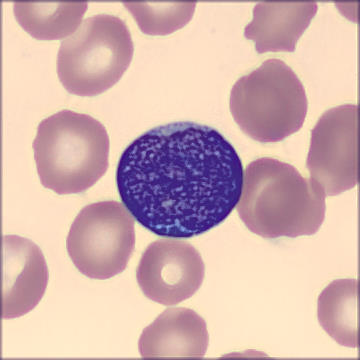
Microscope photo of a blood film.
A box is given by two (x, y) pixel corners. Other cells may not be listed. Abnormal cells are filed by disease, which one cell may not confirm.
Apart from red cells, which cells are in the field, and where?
Undifferentiated blast: (116, 118)-(243, 239)